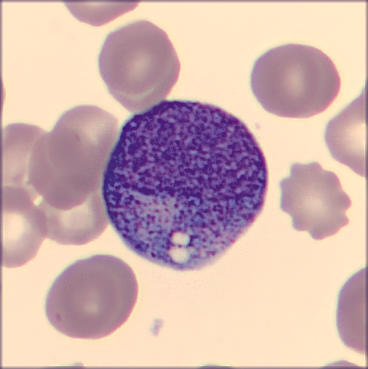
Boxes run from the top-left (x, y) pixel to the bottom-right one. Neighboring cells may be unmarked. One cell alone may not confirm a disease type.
Peripheral blood smear.
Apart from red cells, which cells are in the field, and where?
Promyelocyte: (98, 98) to (270, 272)